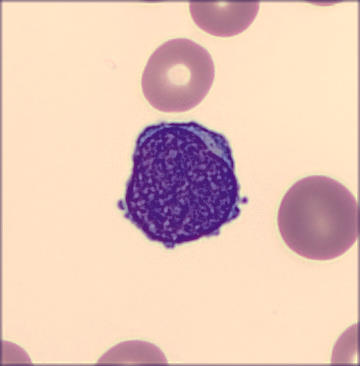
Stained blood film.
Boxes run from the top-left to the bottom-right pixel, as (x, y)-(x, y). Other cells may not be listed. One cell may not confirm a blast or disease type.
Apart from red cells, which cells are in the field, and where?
Lymphoblast: (119, 119)-(242, 248)